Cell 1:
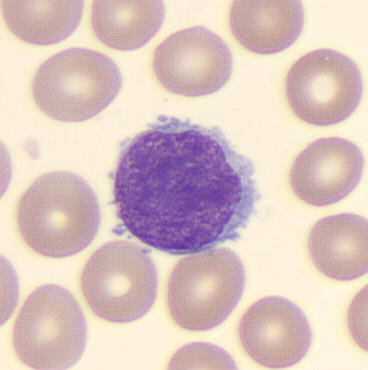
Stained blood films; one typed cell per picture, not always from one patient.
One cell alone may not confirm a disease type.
Mantle cell lymphoma cell.
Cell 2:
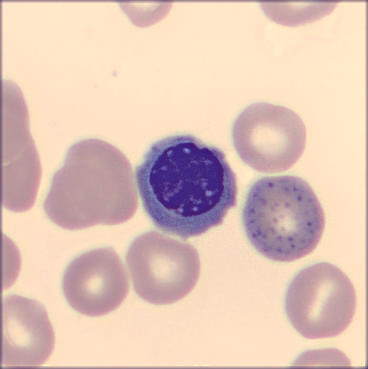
Erythroblast.
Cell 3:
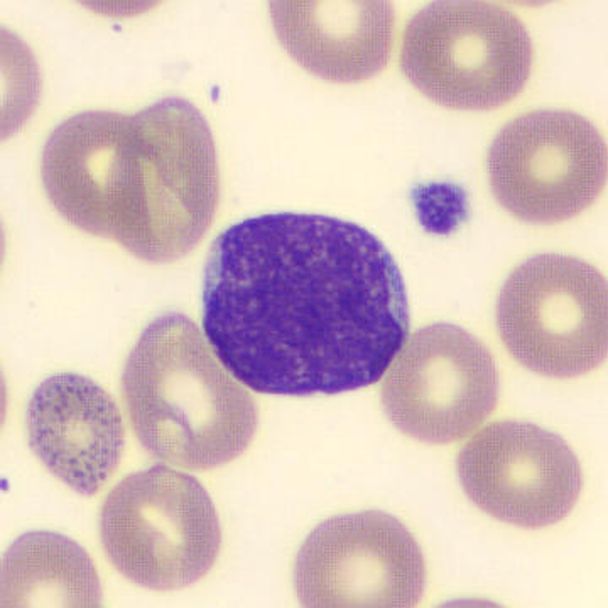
Undifferentiated blast.
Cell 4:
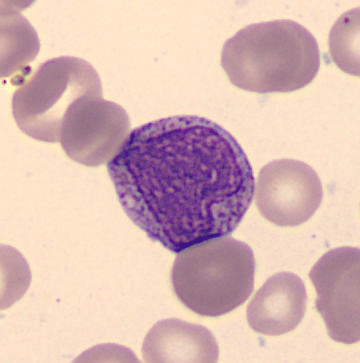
Myelocyte.
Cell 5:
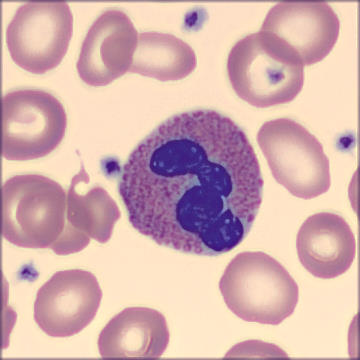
Eosinophil.
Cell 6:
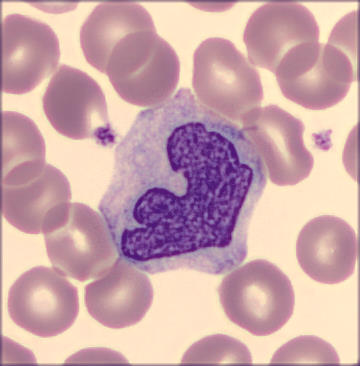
Monocyte.